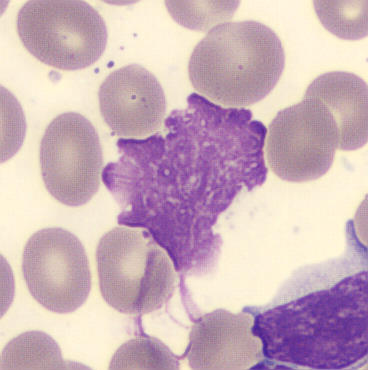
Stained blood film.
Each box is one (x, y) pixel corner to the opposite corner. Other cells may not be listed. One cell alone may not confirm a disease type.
Lysed cell: (102, 93) to (269, 278)